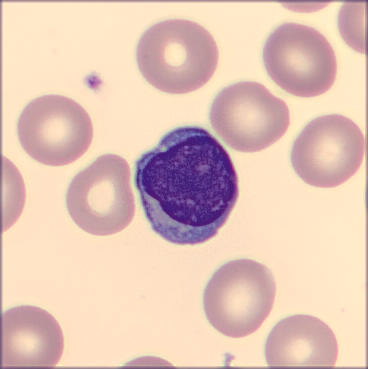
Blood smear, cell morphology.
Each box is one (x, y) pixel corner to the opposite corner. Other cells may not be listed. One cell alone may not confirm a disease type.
Lymphocyte: (133, 122) to (239, 246)